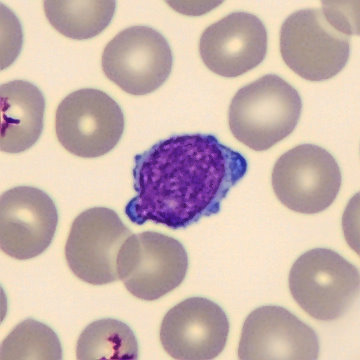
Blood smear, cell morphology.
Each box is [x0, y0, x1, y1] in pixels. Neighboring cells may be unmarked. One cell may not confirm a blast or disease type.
Lymphocyte: [123, 129, 249, 231]